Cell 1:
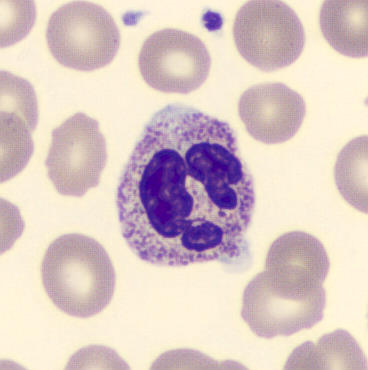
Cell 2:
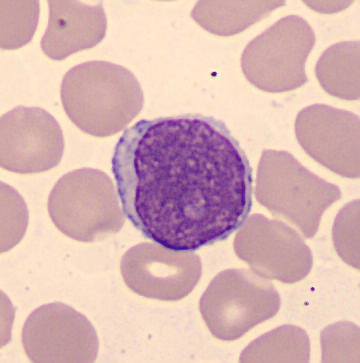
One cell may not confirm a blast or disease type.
Cells from blood smears; they may come from different patients.
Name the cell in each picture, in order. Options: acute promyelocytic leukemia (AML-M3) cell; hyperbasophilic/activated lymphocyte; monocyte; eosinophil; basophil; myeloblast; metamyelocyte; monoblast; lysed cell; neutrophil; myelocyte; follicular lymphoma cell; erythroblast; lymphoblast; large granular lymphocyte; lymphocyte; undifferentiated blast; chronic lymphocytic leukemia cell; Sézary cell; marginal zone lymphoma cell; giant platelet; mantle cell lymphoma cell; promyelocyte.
Cell 1: neutrophil
Cell 2: mantle cell lymphoma cell